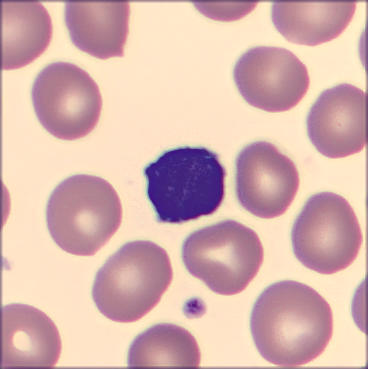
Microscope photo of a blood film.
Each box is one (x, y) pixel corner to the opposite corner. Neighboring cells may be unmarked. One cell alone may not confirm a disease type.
(141, 143) to (227, 223): lymphocyte